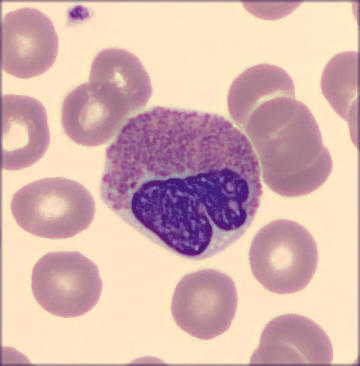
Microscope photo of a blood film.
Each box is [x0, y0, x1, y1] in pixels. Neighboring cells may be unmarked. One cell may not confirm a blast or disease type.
[99, 103, 263, 258]: eosinophil